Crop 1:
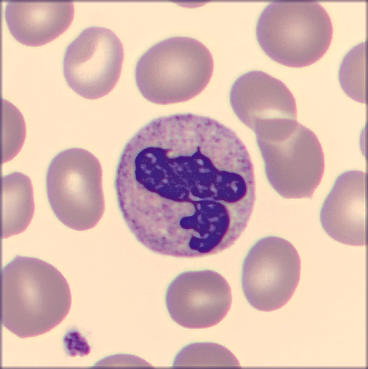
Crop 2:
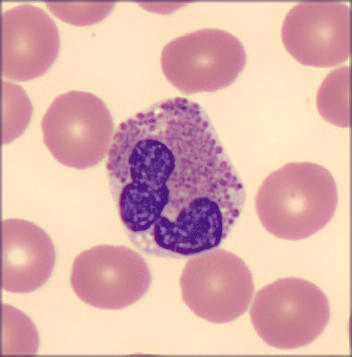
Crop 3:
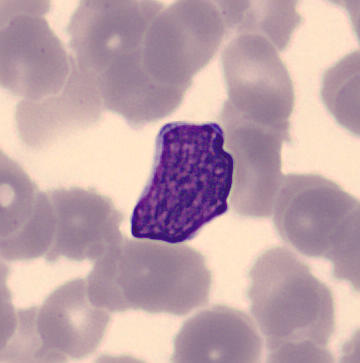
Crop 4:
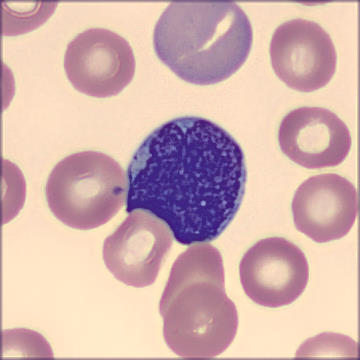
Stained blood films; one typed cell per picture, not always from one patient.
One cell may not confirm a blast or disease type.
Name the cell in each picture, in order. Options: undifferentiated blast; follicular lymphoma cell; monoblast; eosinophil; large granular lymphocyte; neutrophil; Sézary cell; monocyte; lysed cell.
Crop 1: neutrophil
Crop 2: eosinophil
Crop 3: follicular lymphoma cell
Crop 4: undifferentiated blast